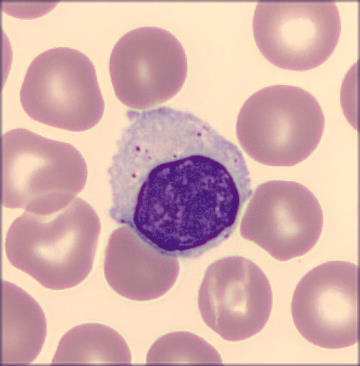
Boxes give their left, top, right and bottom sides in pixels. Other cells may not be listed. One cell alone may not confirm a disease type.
Microscope photo of a blood film.
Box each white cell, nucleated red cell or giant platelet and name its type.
Large granular lymphocyte: left=105, top=106, right=248, bottom=259